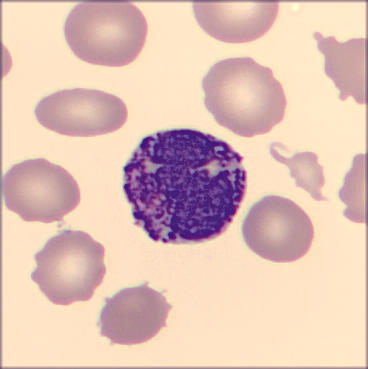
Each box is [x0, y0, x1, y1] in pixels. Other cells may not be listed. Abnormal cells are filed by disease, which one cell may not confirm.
Stained blood film.
Basophil: [120, 125, 248, 246]